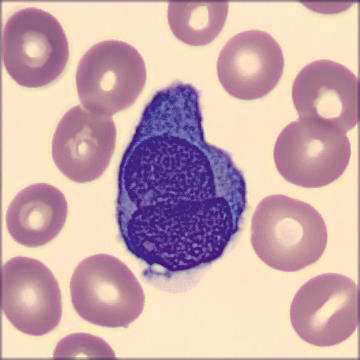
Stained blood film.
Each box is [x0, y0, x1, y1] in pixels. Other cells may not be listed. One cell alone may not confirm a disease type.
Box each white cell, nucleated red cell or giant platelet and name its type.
Acute promyelocytic leukemia (AML-M3) cell: [111, 78, 248, 295]